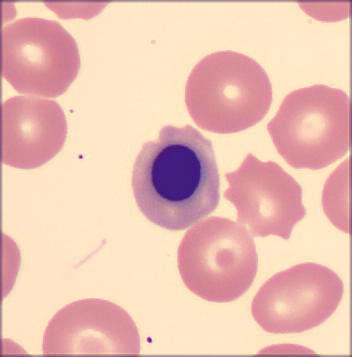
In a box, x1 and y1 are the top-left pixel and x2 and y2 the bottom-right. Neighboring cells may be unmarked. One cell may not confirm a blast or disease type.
Stained blood film.
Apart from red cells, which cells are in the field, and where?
Erythroblast: x1=130 y1=123 x2=221 y2=231